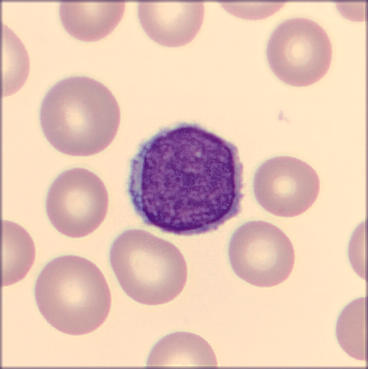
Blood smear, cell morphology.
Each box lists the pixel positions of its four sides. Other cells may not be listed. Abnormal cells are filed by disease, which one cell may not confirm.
left=126, top=120, right=243, bottom=237: marginal zone lymphoma cell